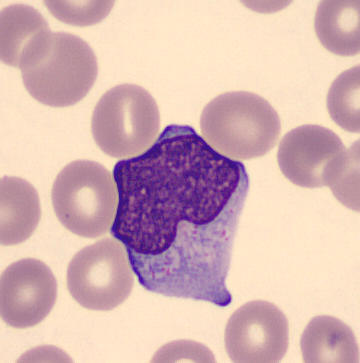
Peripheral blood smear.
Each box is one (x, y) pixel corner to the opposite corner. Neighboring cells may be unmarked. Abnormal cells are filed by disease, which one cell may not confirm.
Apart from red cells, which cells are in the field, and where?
Hyperbasophilic/activated lymphocyte: (105, 122) to (251, 306)